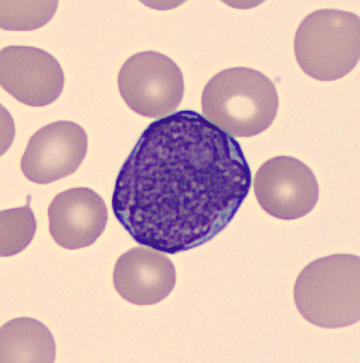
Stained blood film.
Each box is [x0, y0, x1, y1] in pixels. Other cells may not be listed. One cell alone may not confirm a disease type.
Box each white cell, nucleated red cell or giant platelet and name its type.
Lymphoblast: [111, 107, 251, 254]